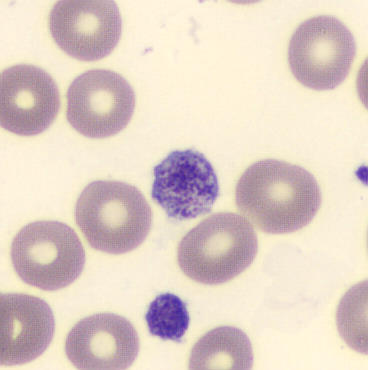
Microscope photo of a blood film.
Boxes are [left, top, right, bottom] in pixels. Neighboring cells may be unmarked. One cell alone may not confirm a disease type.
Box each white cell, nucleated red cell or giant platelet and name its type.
Giant platelet: [151, 145, 223, 219]